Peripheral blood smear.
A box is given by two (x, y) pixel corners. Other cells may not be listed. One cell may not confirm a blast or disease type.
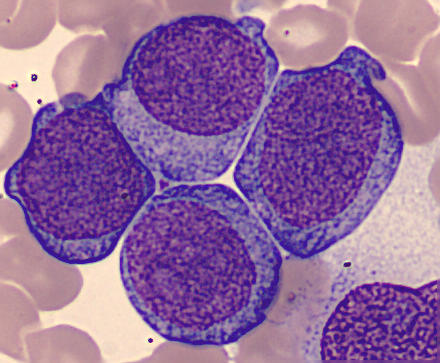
(2, 88)-(158, 264): monoblast
(117, 181)-(287, 348): monoblast
(240, 44)-(410, 259): monoblast
(316, 271)-(439, 363): monoblast
4 cells are marked: monoblast (4).